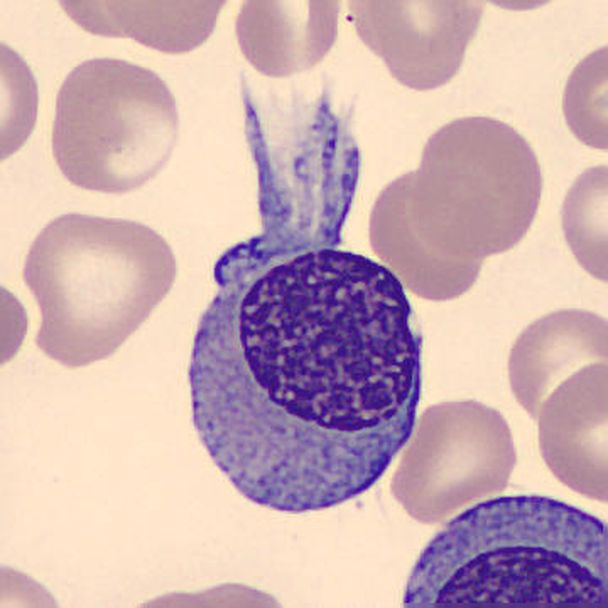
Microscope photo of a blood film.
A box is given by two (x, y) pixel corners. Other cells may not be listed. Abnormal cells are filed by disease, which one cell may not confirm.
Erythroblast: (140, 189)-(440, 509)
Monoblast: (377, 484)-(589, 608)